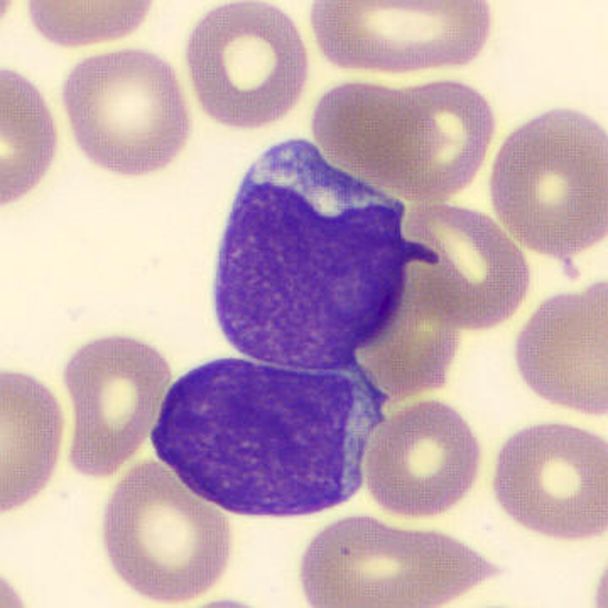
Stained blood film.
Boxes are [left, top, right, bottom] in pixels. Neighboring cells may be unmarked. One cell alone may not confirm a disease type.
Myeloblast: [151, 341, 387, 521]
Myeloblast: [208, 136, 411, 372]